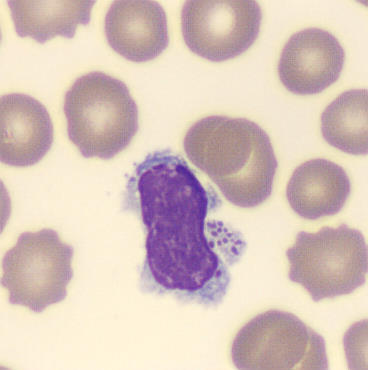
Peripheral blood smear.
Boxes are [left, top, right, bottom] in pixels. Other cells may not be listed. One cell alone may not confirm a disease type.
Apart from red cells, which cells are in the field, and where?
Large granular lymphocyte: [121, 146, 238, 307]